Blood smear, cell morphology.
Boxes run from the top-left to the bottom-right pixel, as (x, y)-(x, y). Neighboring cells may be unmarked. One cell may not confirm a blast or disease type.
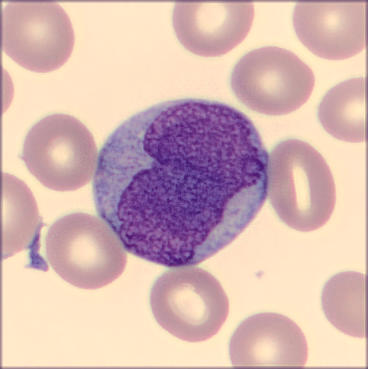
Monoblast: (93, 96)-(270, 269)